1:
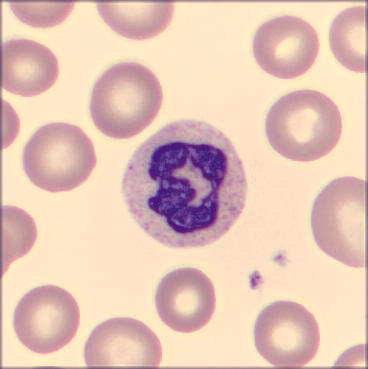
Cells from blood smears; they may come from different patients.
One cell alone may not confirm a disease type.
Neutrophil.
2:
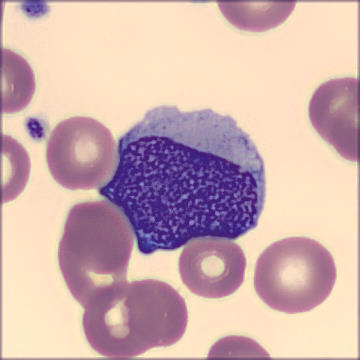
Myeloblast.